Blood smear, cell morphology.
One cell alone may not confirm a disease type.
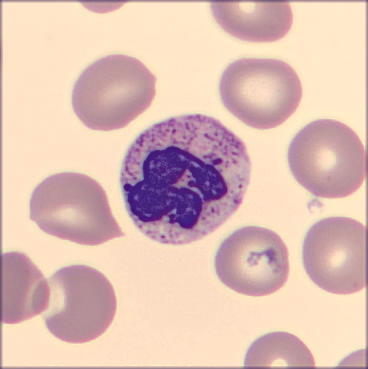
This is a neutrophil.